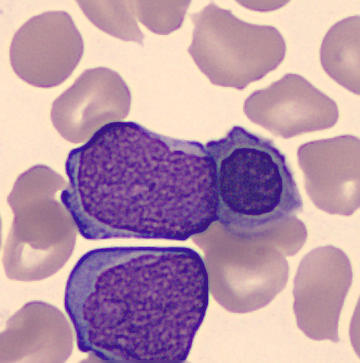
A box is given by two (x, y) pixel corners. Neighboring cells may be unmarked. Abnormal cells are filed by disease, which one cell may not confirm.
Blood smear, cell morphology.
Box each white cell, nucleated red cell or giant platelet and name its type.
3 cells are marked: myeloblast (2) and erythroblast (1).
Myeloblast: (61, 119)-(218, 244)
Myeloblast: (63, 241)-(211, 362)
Erythroblast: (219, 128)-(311, 223)